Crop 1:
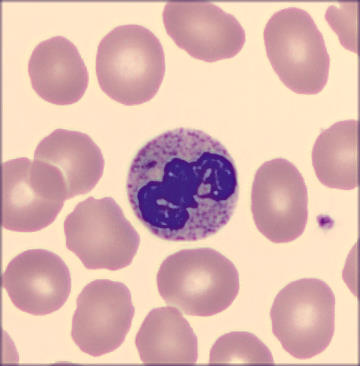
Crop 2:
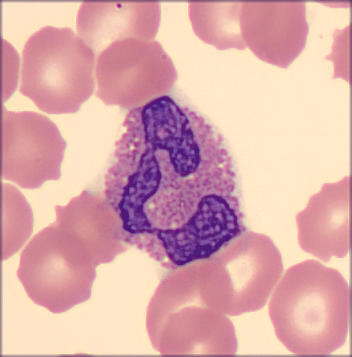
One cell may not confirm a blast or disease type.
Cells from blood smears; they may come from different patients.
Crop 1: neutrophil
Crop 2: eosinophil